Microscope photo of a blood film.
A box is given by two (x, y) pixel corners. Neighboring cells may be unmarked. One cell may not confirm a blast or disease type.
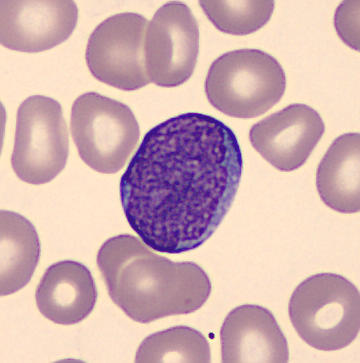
Lymphoblast: (119, 110)-(245, 256)